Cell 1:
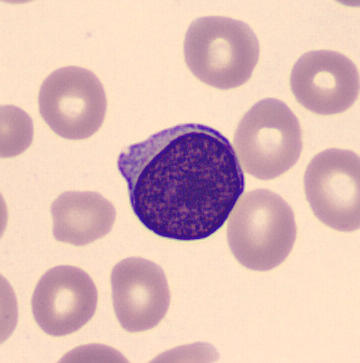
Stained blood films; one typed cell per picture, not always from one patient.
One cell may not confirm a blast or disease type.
Lymphocyte.
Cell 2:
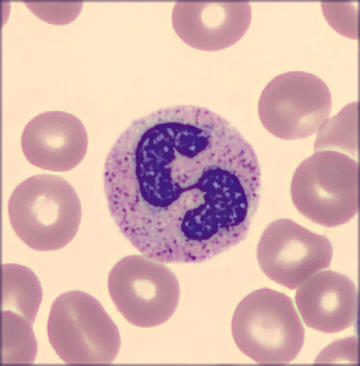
Neutrophil.
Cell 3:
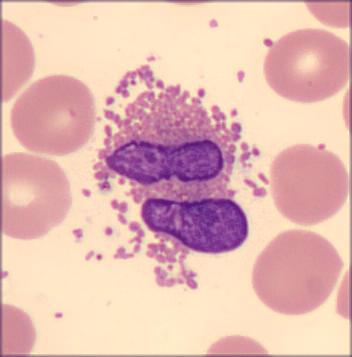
Eosinophil.
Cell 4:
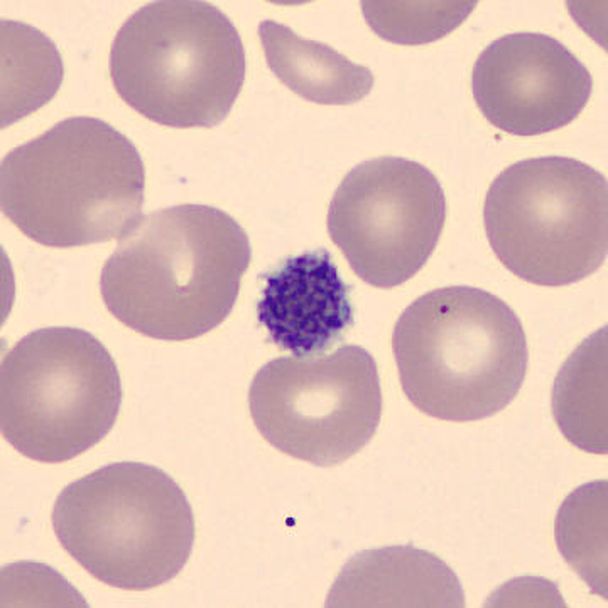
Giant platelet.